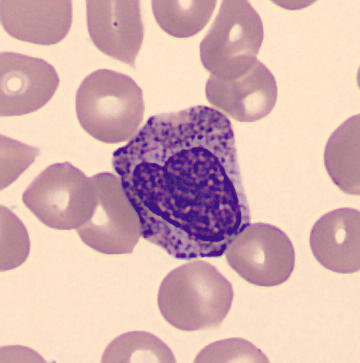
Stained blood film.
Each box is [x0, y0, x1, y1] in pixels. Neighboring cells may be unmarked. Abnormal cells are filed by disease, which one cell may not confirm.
Metamyelocyte: [111, 104, 252, 260]